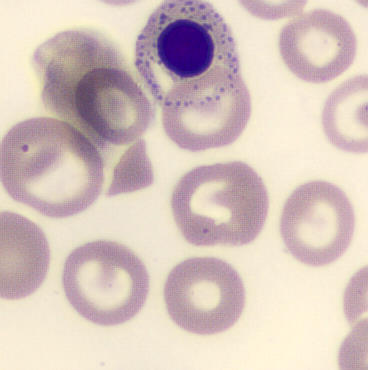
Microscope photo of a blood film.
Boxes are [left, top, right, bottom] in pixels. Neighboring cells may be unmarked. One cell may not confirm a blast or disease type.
Erythroblast: [134, 0, 249, 143]